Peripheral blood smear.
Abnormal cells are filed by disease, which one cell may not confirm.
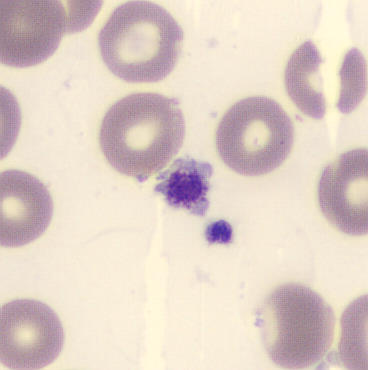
The cell is a giant platelet.